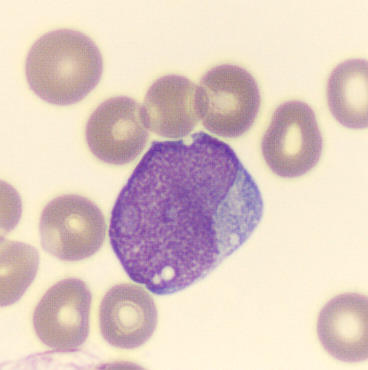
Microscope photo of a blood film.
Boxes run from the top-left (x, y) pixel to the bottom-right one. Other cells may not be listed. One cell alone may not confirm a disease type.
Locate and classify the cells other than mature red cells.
Undifferentiated blast: (105, 128) to (266, 297)